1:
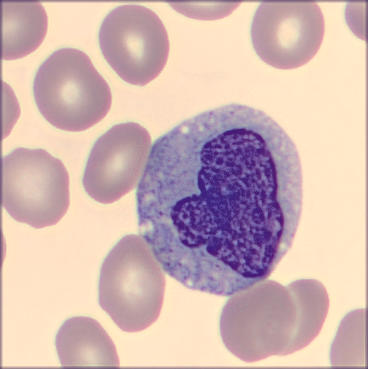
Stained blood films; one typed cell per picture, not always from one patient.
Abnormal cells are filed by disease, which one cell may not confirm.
Monocyte.
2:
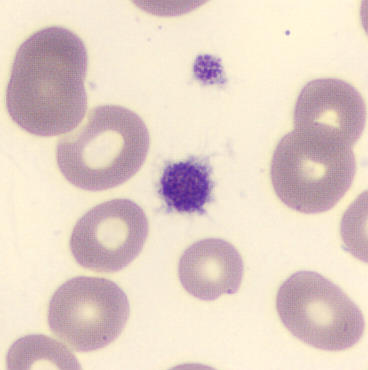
Giant platelet.
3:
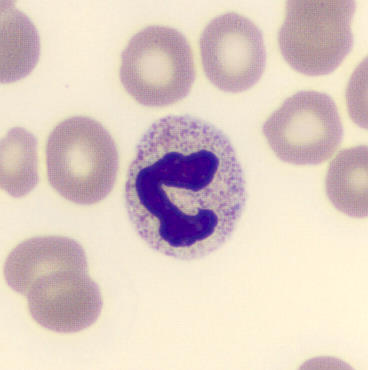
Neutrophil.
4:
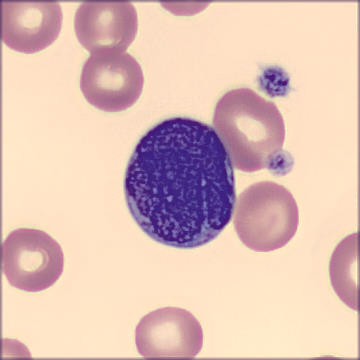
Acute promyelocytic leukemia (AML-M3) cell.
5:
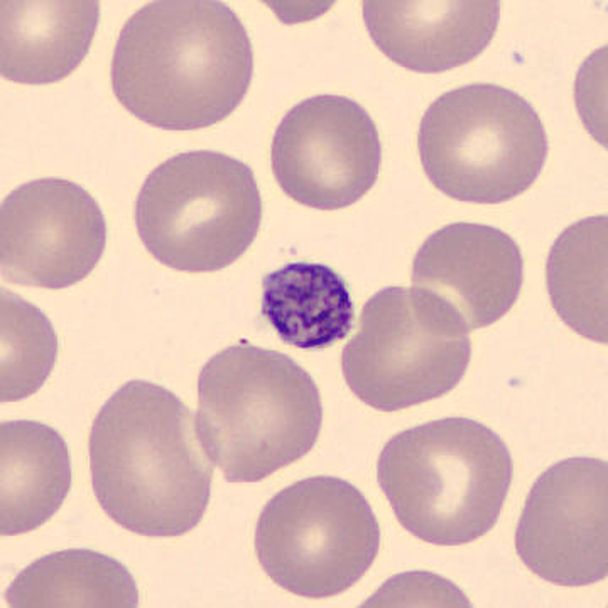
Giant platelet.
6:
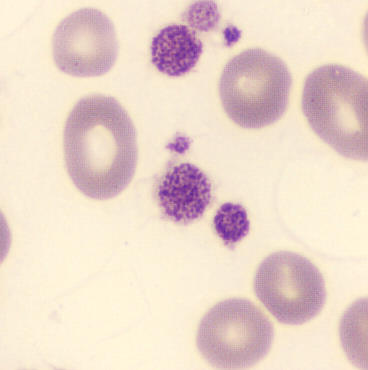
Giant platelet.
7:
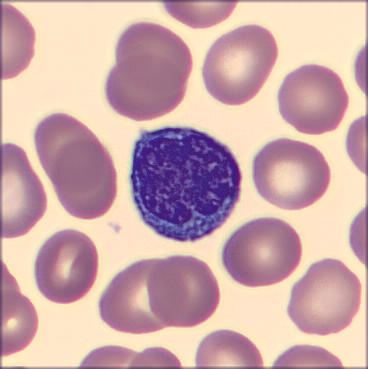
Lymphocyte.
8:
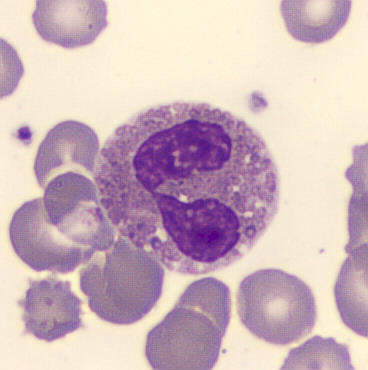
Eosinophil.